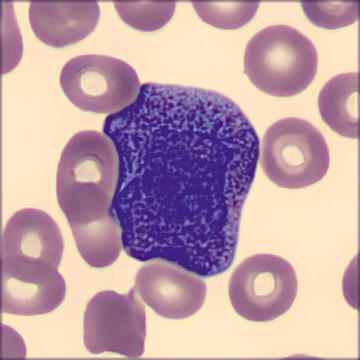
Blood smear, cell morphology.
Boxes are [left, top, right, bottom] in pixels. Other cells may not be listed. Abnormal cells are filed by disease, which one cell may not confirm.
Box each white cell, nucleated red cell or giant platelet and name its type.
Acute promyelocytic leukemia (AML-M3) cell: [104, 82, 261, 279]